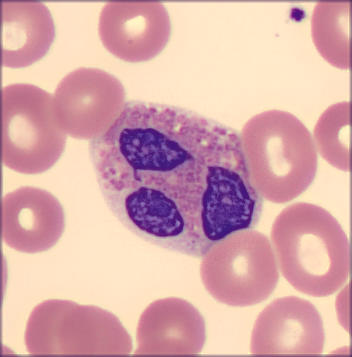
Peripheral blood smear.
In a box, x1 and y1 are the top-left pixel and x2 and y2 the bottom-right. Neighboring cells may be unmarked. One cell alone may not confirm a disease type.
x1=90 y1=99 x2=258 y2=259: eosinophil